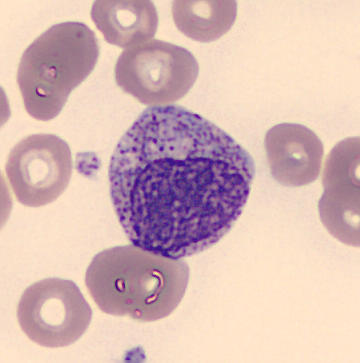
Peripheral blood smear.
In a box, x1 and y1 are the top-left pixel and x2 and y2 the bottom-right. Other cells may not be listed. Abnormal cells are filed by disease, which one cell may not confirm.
Myelocyte: x1=106 y1=103 x2=255 y2=261